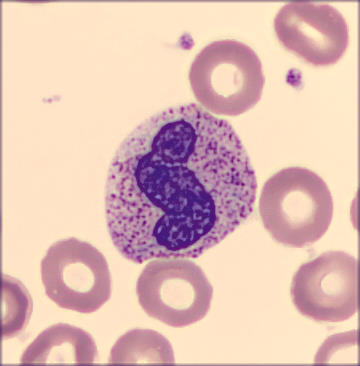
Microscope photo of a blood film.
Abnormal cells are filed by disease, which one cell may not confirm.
Neutrophil.